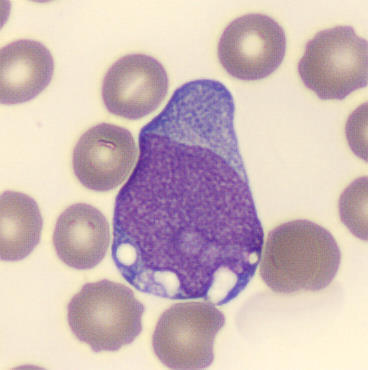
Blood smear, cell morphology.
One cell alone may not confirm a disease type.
This is an undifferentiated blast.